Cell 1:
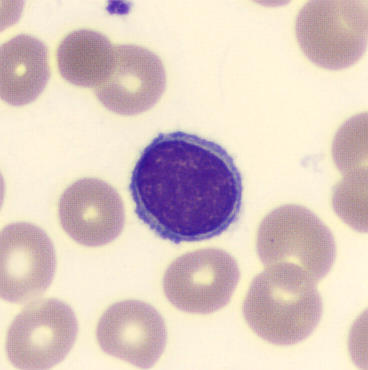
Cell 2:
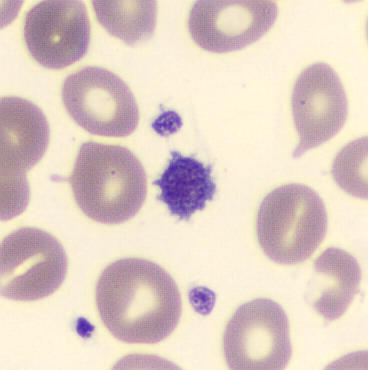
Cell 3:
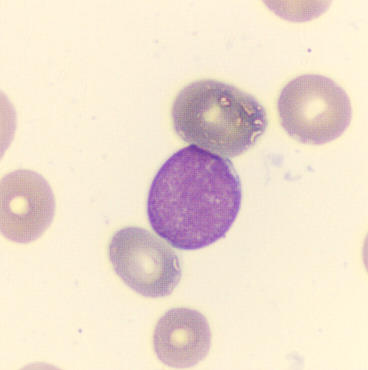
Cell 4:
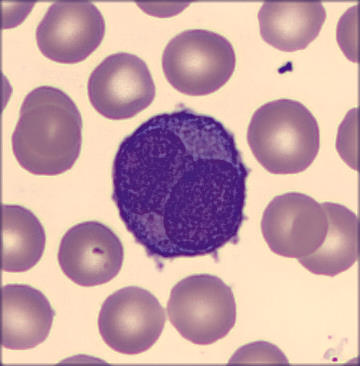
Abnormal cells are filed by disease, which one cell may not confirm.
Separate pictures from peripheral blood smears.
Cell 1: marginal zone lymphoma cell
Cell 2: giant platelet
Cell 3: lymphoblast
Cell 4: acute promyelocytic leukemia (AML-M3) cell